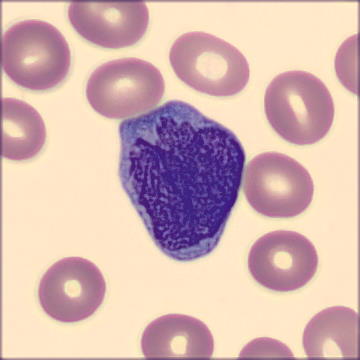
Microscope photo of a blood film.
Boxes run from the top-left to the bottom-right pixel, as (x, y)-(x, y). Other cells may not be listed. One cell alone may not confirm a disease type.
Acute promyelocytic leukemia (AML-M3) cell: (116, 100)-(249, 262)